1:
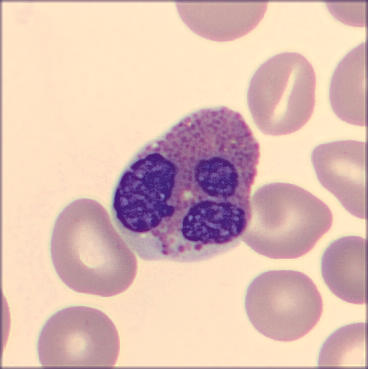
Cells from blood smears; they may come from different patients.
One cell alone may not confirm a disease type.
Eosinophil.
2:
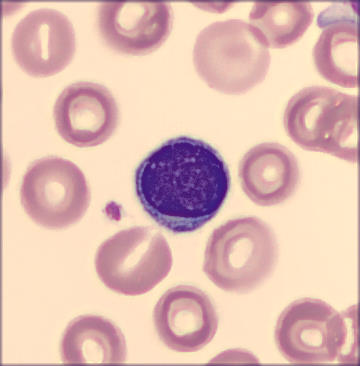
Lymphocyte.